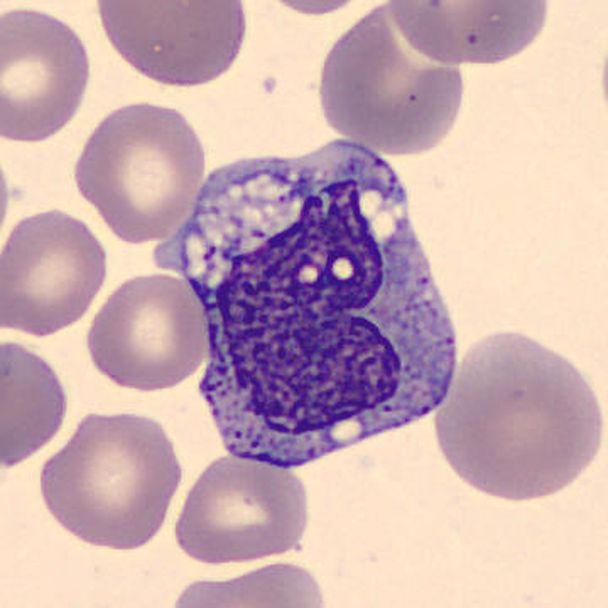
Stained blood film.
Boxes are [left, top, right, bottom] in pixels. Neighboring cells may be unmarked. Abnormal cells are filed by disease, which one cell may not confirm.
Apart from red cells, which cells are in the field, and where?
Monocyte: [163, 132, 460, 473]